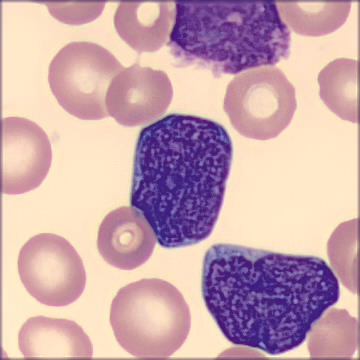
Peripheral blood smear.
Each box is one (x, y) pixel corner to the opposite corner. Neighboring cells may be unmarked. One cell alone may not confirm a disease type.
3 cells are marked: undifferentiated blast (2) and lymphocyte (1).
Undifferentiated blast: (127, 112) to (235, 248)
Lymphocyte: (163, 0) to (296, 88)
Undifferentiated blast: (200, 240) to (336, 355)